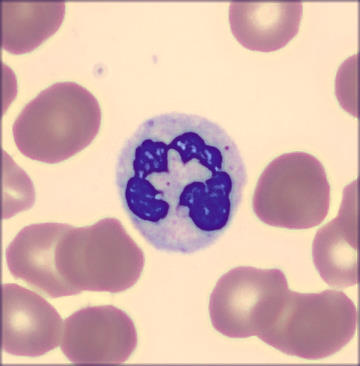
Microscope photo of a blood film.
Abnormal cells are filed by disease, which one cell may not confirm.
Neutrophil.